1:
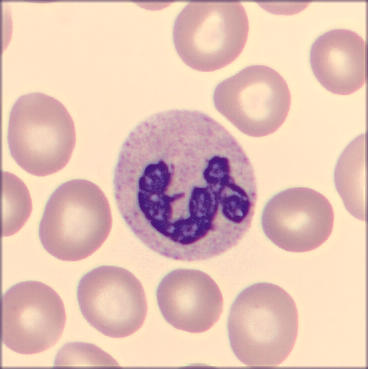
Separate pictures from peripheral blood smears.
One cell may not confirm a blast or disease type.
Neutrophil.
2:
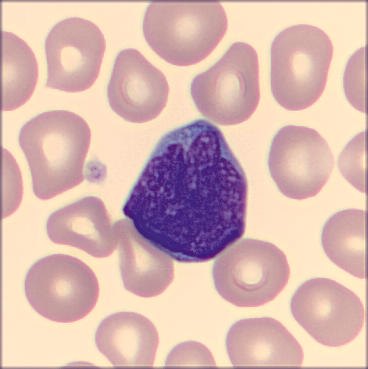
Lymphoblast.
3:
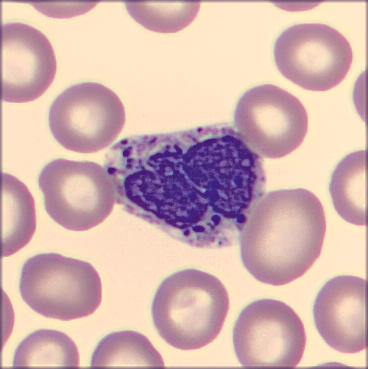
Basophil.
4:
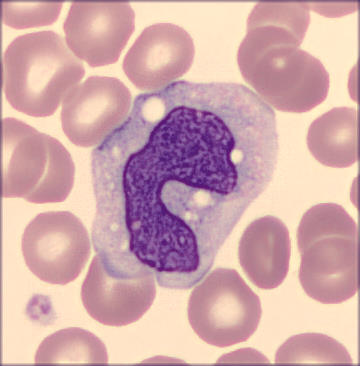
Monocyte.
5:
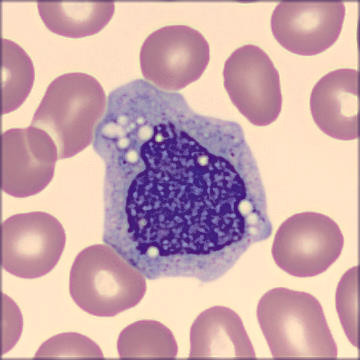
Monocyte.
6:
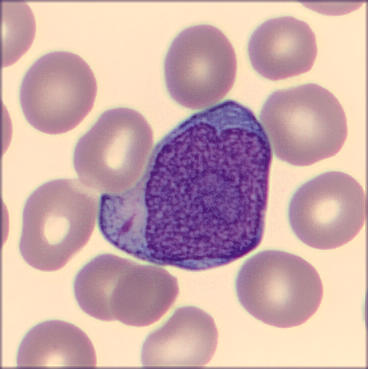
Myeloblast.